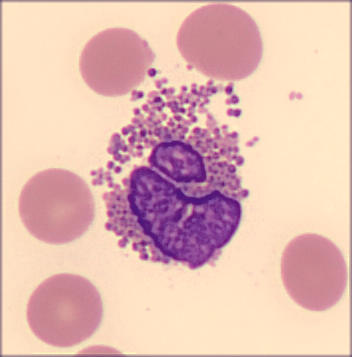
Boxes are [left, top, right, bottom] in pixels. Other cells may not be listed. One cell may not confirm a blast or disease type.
Stained blood film.
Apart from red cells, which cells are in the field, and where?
Eosinophil: [101, 76, 247, 271]